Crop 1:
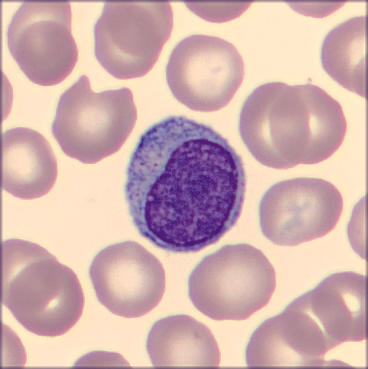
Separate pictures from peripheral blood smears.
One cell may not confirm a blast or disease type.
Large granular lymphocyte.
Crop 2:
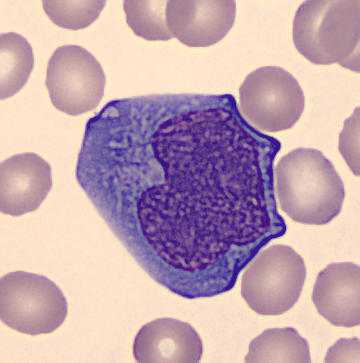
Hyperbasophilic/activated lymphocyte.